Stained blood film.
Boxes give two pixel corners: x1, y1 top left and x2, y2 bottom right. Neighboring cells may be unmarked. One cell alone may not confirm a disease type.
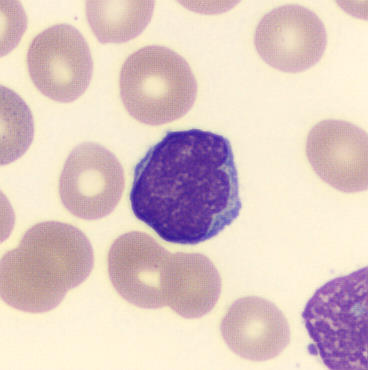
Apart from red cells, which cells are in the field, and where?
Mantle cell lymphoma cell: x1=128 y1=125 x2=244 y2=246